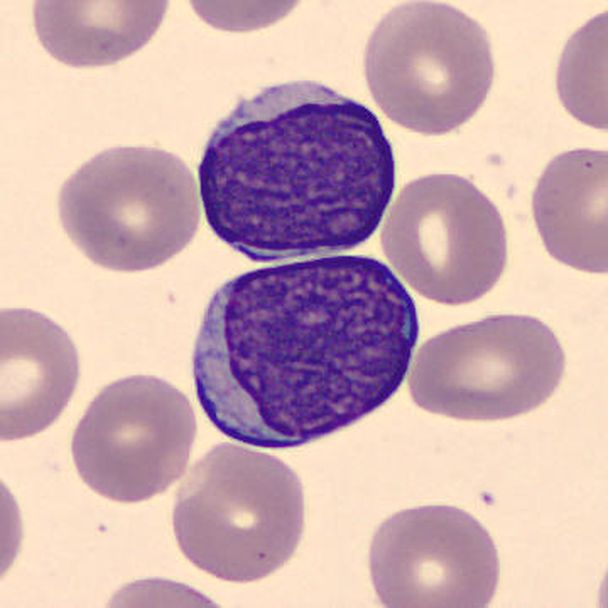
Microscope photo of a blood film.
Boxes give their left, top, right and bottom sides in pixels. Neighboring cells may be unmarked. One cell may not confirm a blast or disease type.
Marginal zone lymphoma cell: left=193, top=251, right=419, bottom=452
Marginal zone lymphoma cell: left=199, top=76, right=396, bottom=264